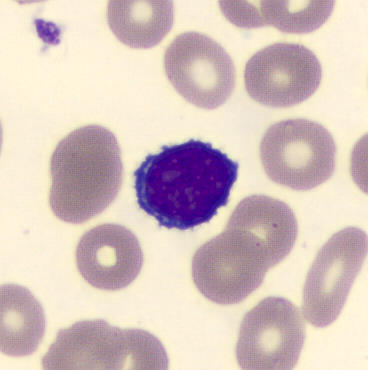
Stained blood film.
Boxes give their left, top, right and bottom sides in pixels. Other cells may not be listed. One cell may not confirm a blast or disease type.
left=132, top=136, right=239, bottom=231: lymphocyte